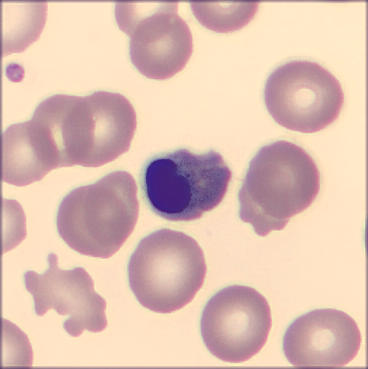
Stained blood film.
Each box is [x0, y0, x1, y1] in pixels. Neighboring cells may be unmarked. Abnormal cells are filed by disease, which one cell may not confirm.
[140, 146, 230, 222]: erythroblast